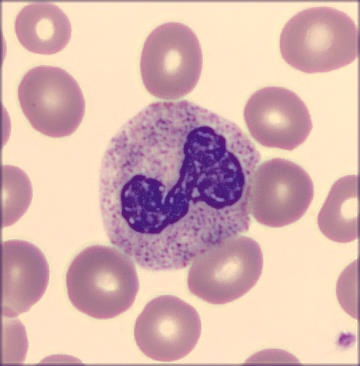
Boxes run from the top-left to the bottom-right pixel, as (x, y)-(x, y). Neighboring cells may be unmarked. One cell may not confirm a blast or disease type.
Stained blood film.
Neutrophil: (94, 98)-(259, 272)